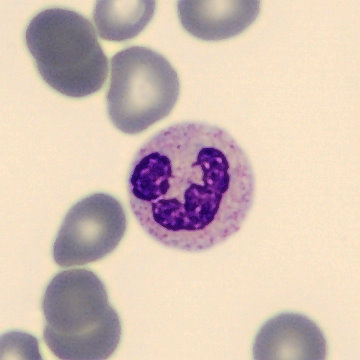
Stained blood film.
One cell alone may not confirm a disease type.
Neutrophil.